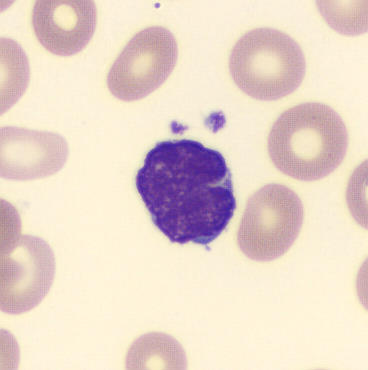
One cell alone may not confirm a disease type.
Peripheral blood smear.
This is a mantle cell lymphoma cell.